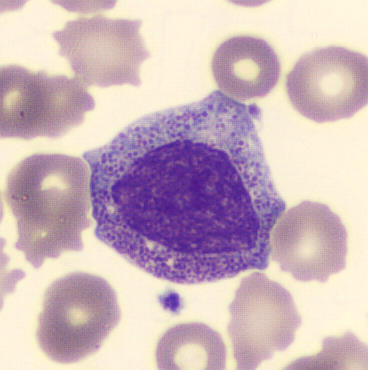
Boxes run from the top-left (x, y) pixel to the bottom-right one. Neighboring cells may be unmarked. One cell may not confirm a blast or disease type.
Blood smear, cell morphology.
(86, 92) to (286, 285): promyelocyte